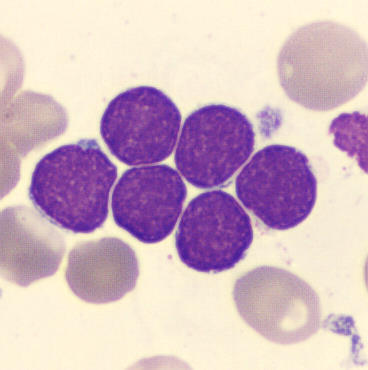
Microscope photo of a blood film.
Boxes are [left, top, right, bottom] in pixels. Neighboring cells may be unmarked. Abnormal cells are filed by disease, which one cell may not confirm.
[28, 137, 116, 232]: follicular lymphoma cell
[175, 100, 254, 187]: follicular lymphoma cell